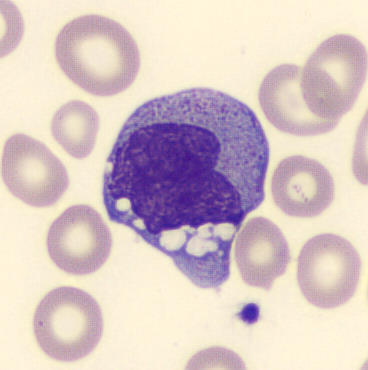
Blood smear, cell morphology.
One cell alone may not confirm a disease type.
Classified as a monocyte.